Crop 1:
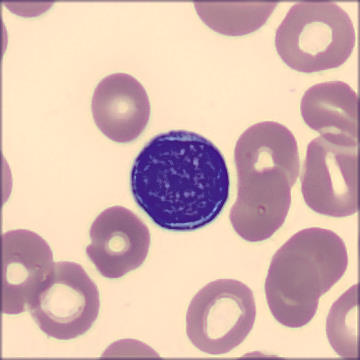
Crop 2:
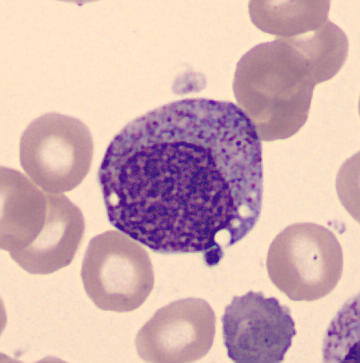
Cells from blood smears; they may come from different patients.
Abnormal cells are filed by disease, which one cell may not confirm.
Crop 1: lymphocyte
Crop 2: promyelocyte